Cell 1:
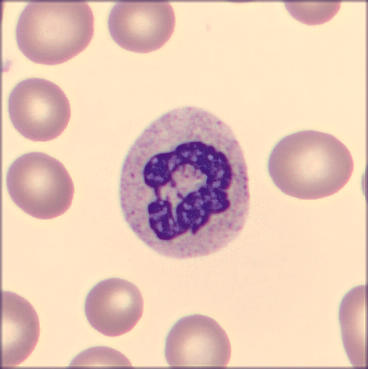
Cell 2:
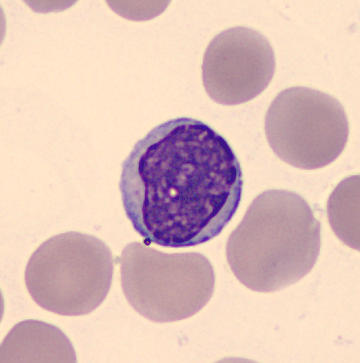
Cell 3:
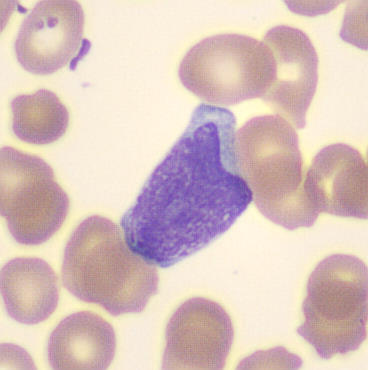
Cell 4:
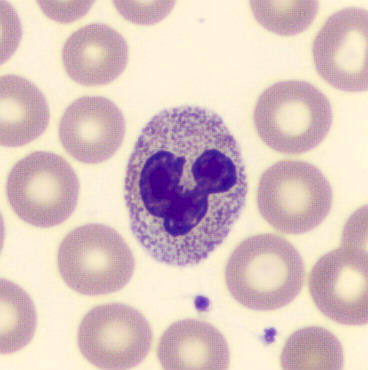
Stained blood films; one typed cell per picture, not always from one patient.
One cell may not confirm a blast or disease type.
Cell 1: neutrophil
Cell 2: chronic lymphocytic leukemia cell
Cell 3: undifferentiated blast
Cell 4: neutrophil